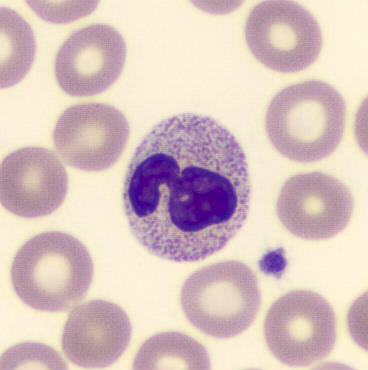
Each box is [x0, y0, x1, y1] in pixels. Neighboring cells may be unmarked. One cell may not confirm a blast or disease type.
Stained blood film.
Neutrophil: [122, 111, 254, 265]